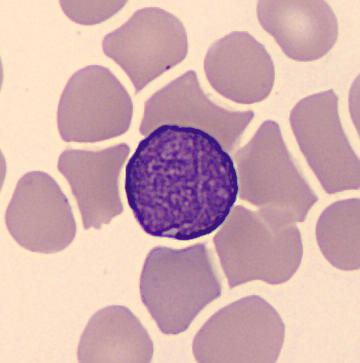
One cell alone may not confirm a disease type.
Blood smear, cell morphology.
The cell is a follicular lymphoma cell.